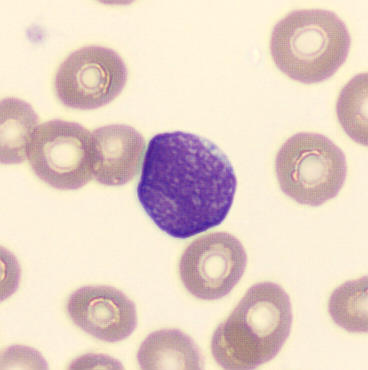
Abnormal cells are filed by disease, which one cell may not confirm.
Stained blood film.
Lymphoblast.